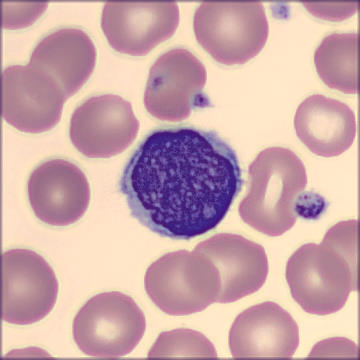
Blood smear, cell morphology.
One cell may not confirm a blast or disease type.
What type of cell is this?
The cell is a chronic lymphocytic leukemia cell.